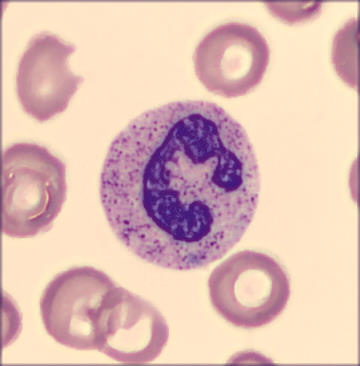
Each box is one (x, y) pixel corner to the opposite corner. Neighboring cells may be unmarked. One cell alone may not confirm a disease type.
Stained blood film.
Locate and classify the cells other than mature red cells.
Neutrophil: (96, 97) to (260, 272)